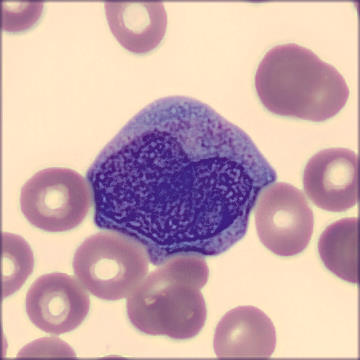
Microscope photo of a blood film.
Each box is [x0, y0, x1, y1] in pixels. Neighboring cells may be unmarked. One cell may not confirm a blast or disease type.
Acute promyelocytic leukemia (AML-M3) cell: [85, 97, 271, 267]